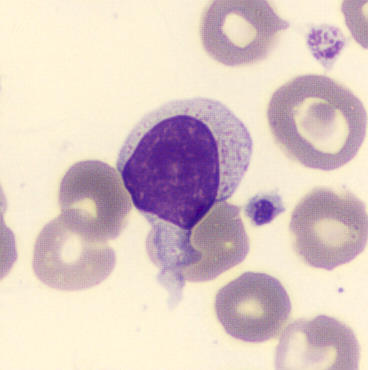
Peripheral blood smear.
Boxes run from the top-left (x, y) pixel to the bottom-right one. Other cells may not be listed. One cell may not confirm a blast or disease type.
Large granular lymphocyte: (116, 96) to (254, 269)